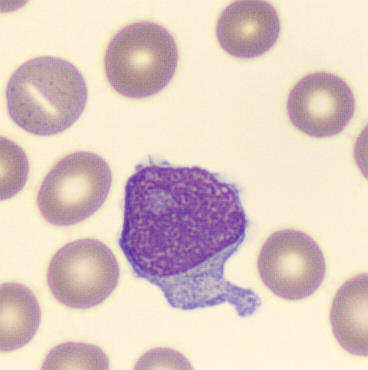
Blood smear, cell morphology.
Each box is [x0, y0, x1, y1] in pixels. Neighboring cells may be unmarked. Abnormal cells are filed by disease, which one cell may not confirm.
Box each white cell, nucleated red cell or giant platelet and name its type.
Undifferentiated blast: [113, 155, 251, 311]